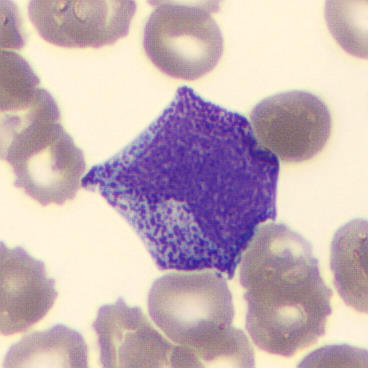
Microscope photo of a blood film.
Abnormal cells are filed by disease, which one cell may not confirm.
Promyelocyte.